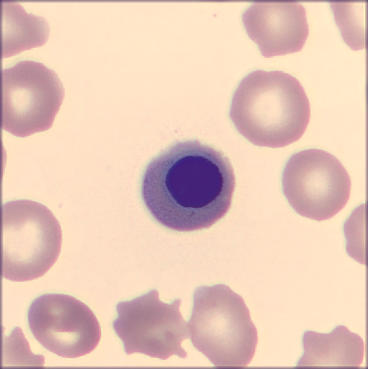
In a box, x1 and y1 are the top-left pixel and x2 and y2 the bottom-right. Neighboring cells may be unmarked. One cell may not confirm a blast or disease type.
Stained blood film.
x1=140 y1=137 x2=235 y2=233: erythroblast